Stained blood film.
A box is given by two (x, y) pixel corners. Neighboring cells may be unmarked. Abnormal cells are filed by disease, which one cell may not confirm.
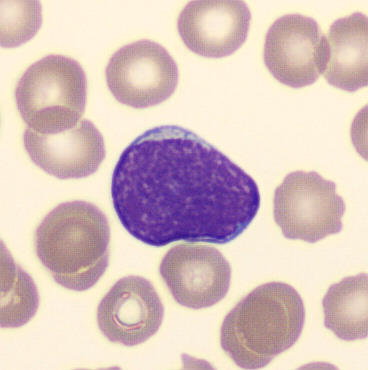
Mantle cell lymphoma cell: (107, 121)-(263, 250)